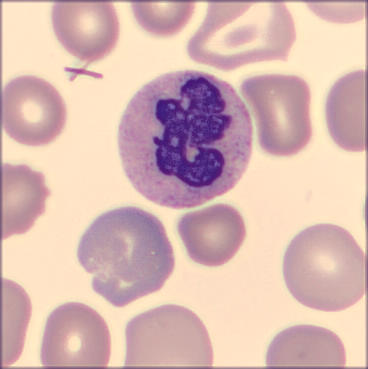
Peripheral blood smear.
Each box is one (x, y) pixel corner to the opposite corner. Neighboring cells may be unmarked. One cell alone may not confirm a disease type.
Neutrophil: (115, 67) to (253, 210)